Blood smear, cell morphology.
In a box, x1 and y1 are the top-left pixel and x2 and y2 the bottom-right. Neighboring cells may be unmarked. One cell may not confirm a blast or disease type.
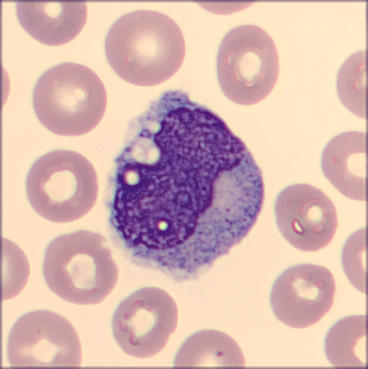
x1=106 y1=88 x2=263 y2=284: monocyte